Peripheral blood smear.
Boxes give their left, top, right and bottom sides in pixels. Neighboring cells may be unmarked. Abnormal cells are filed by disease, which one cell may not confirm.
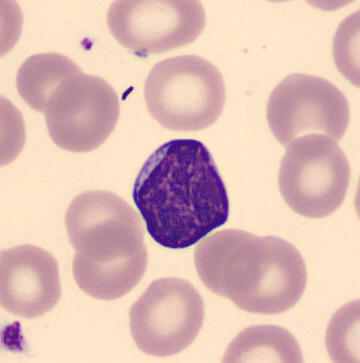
Chronic lymphocytic leukemia cell: left=130, top=136, right=229, bottom=250